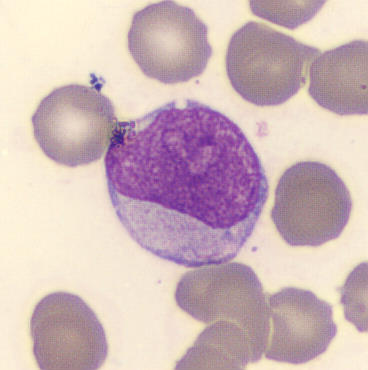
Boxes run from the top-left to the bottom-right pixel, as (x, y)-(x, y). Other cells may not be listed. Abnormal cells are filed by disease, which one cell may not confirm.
Peripheral blood smear.
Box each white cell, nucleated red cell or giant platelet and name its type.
Monoblast: (102, 96)-(272, 271)